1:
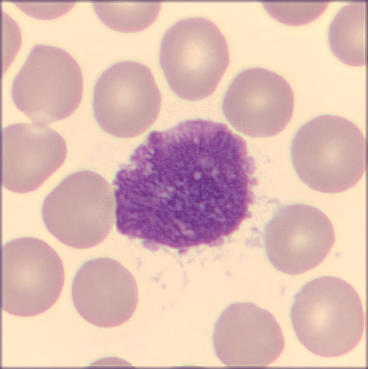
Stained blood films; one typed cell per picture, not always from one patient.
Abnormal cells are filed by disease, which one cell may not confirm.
Lysed cell.
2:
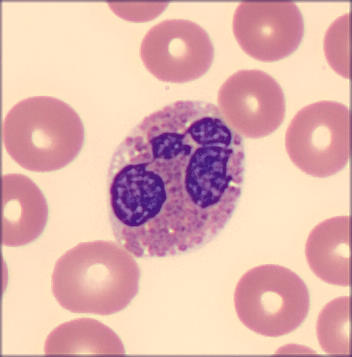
Eosinophil.
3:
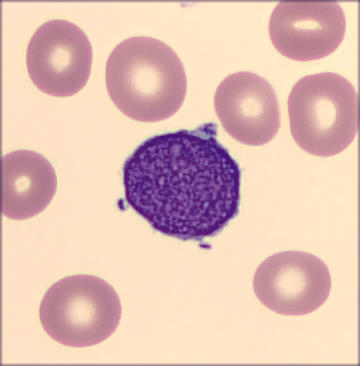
Lymphoblast.
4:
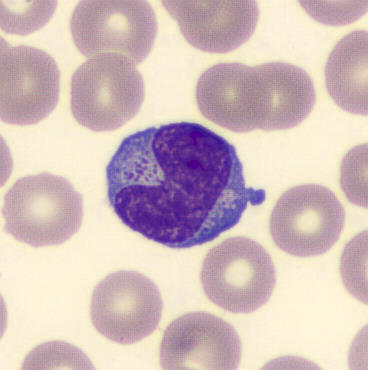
Hyperbasophilic/activated lymphocyte.